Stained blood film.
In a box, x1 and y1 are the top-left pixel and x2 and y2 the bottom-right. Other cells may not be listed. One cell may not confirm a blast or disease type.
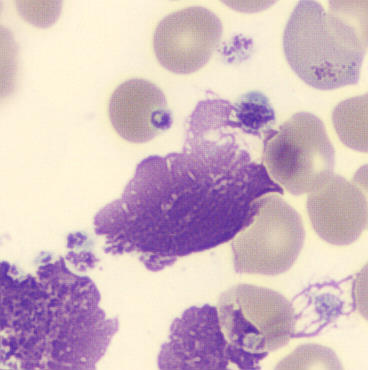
x1=0 y1=239 x2=120 y2=370: lysed cell
x1=75 y1=125 x2=266 y2=248: lysed cell